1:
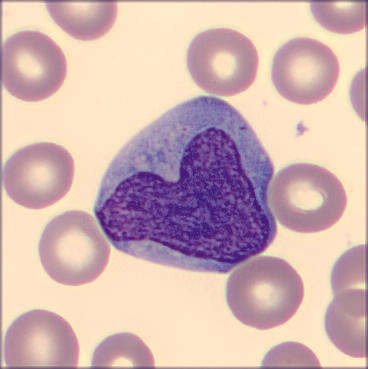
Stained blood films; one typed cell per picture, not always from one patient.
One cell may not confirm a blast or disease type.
Hyperbasophilic/activated lymphocyte.
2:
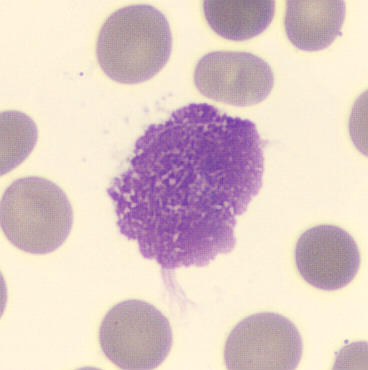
Lysed cell.
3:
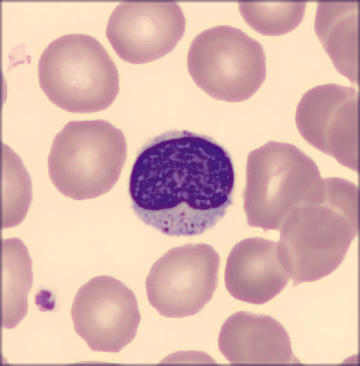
Large granular lymphocyte.
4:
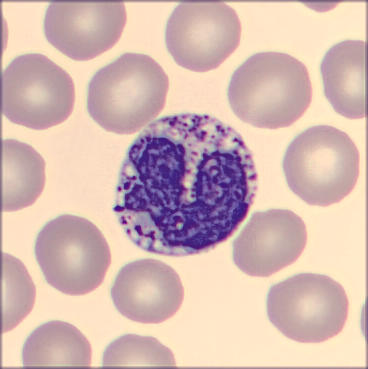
Basophil.